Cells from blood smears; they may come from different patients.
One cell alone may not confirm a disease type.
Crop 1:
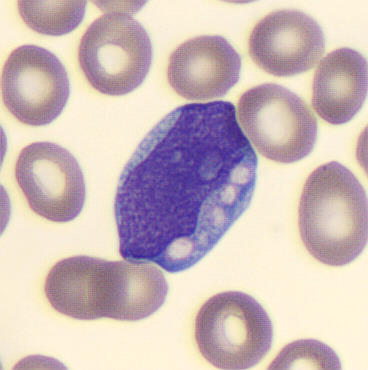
Myeloblast.
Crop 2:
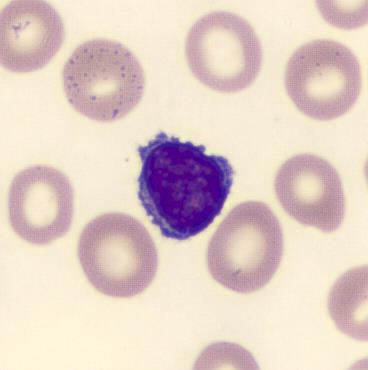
Lymphocyte.
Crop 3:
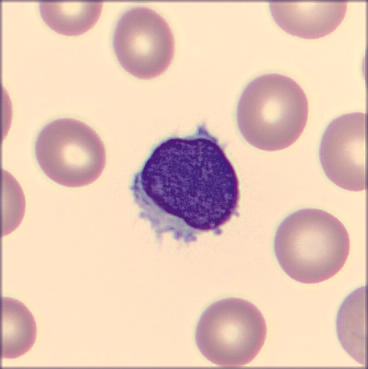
Lymphocyte.
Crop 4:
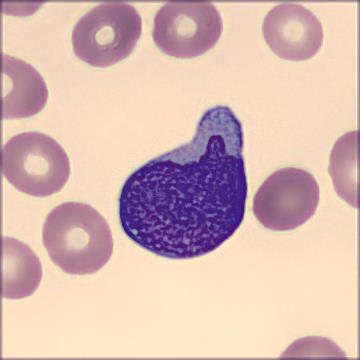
Undifferentiated blast.
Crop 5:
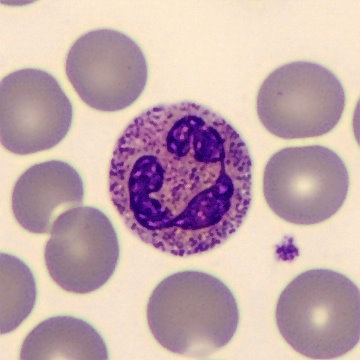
Neutrophil.
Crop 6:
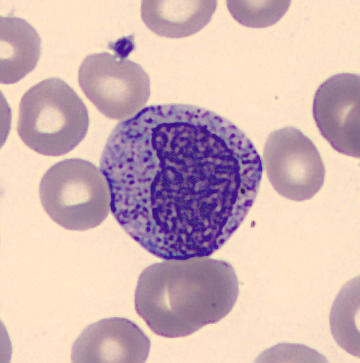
Myelocyte.
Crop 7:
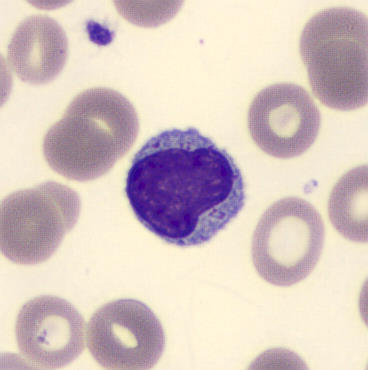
Lymphocyte.
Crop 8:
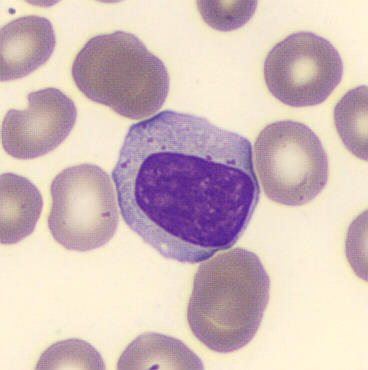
Large granular lymphocyte.